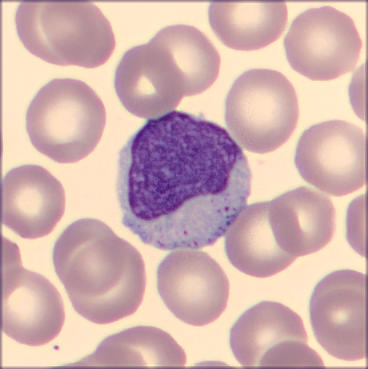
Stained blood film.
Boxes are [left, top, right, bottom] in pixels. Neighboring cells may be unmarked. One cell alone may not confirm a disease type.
[112, 107, 251, 251]: large granular lymphocyte